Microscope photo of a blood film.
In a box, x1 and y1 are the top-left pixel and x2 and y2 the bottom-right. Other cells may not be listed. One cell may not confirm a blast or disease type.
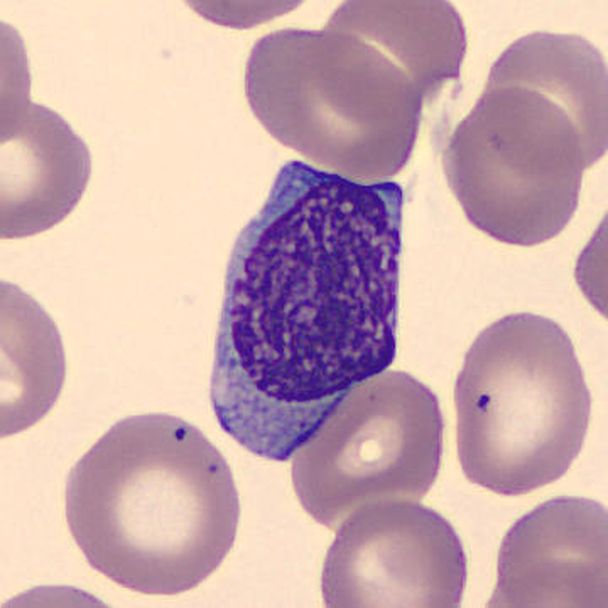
Undifferentiated blast: x1=207 y1=162 x2=407 y2=458